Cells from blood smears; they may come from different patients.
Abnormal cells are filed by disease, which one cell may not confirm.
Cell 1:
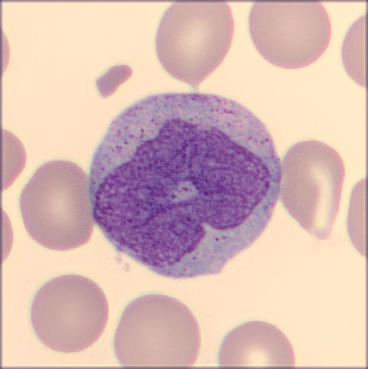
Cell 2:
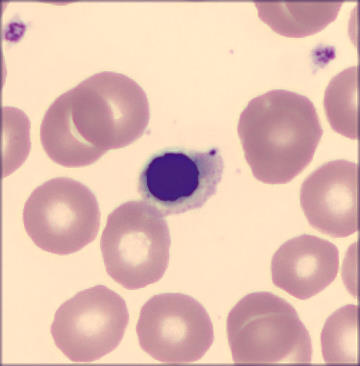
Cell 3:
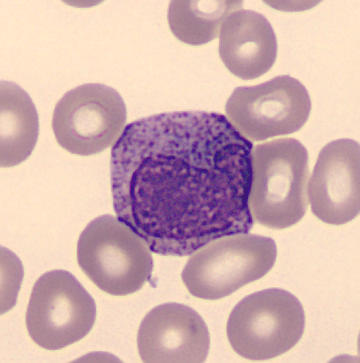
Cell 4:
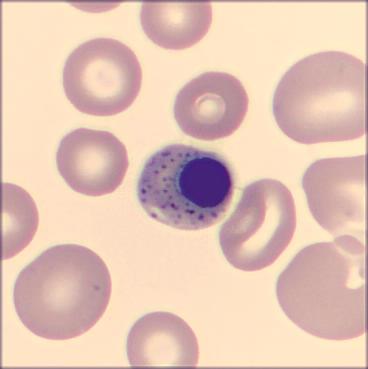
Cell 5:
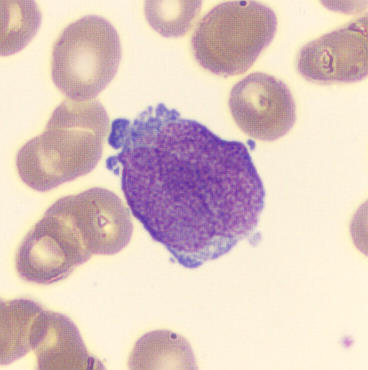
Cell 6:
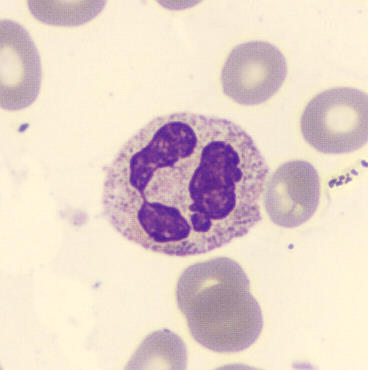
Cell 1: monocyte
Cell 2: erythroblast
Cell 3: myelocyte
Cell 4: erythroblast
Cell 5: acute promyelocytic leukemia (AML-M3) cell
Cell 6: neutrophil